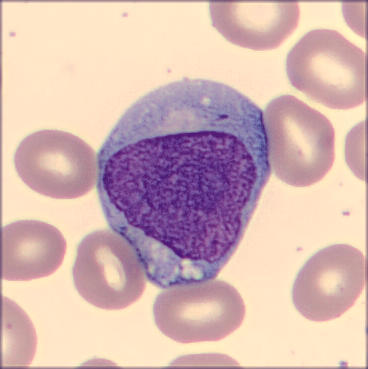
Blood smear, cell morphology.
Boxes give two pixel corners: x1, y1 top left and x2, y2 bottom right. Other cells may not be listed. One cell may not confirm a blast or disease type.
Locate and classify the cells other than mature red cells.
Monoblast: x1=94 y1=77 x2=270 y2=289